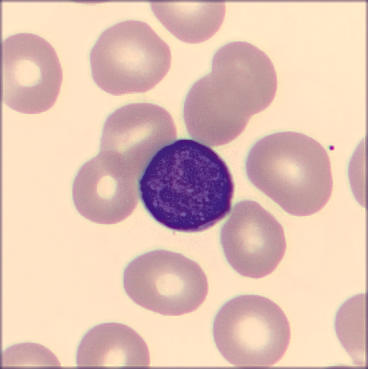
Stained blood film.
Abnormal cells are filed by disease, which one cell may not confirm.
Chronic lymphocytic leukemia cell.